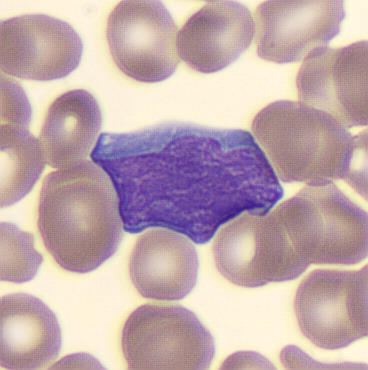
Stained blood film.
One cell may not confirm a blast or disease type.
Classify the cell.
This is a myeloblast.